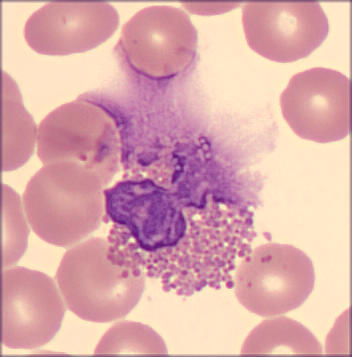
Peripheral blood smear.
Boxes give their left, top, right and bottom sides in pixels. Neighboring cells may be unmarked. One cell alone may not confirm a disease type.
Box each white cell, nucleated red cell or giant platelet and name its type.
Eosinophil: left=104, top=87, right=261, bottom=294